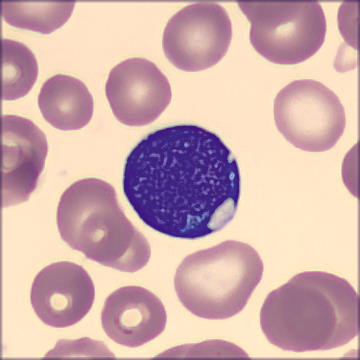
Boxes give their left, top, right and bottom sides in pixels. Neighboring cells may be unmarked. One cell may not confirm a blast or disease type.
Blood smear, cell morphology.
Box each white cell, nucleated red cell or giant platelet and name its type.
Lymphoblast: left=121, top=121, right=243, bottom=241